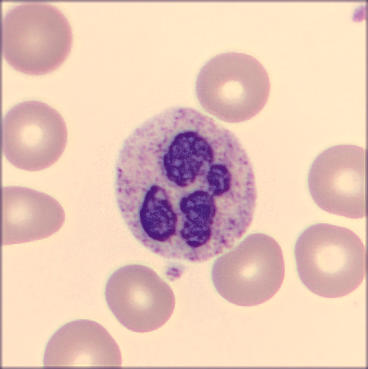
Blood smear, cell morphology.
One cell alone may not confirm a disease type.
Classified as a neutrophil.